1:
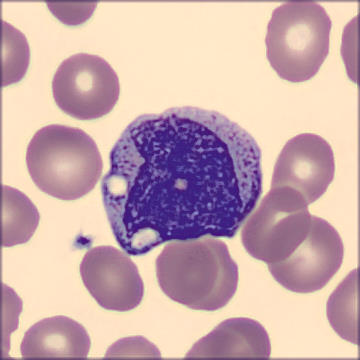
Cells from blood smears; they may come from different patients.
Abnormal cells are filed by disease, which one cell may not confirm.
Acute promyelocytic leukemia (AML-M3) cell.
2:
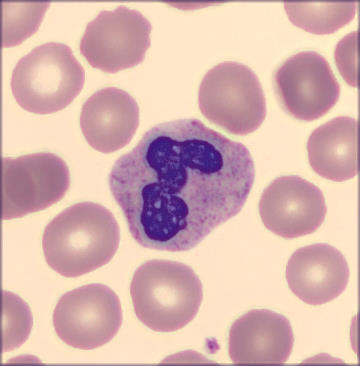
Neutrophil.
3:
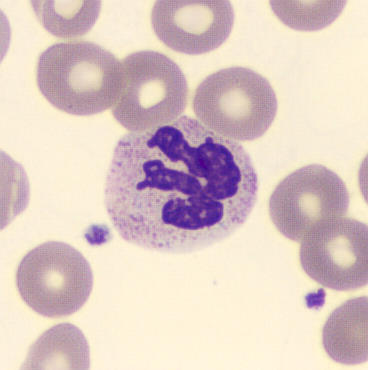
Neutrophil.
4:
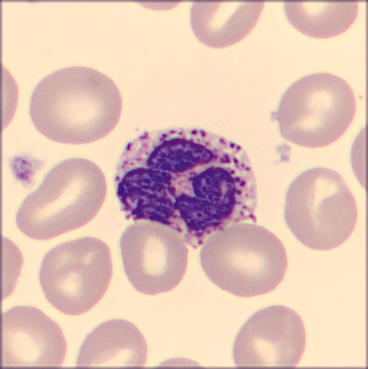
Basophil.